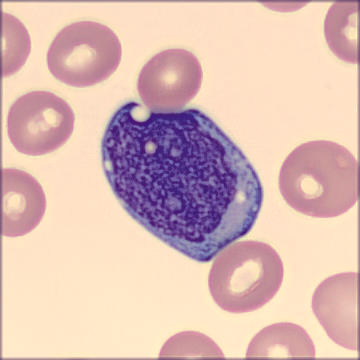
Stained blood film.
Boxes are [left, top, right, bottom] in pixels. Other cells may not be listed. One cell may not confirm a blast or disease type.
Undifferentiated blast: [97, 100, 264, 262]